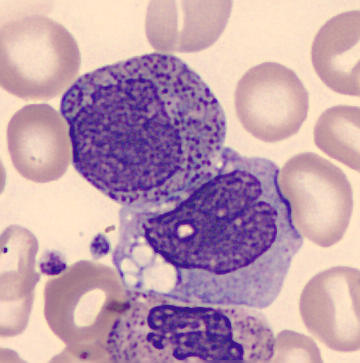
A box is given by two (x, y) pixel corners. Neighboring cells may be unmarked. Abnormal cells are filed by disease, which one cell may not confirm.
Peripheral blood smear.
Myelocyte: (59, 53)-(225, 213)
Monocyte: (84, 160)-(281, 304)